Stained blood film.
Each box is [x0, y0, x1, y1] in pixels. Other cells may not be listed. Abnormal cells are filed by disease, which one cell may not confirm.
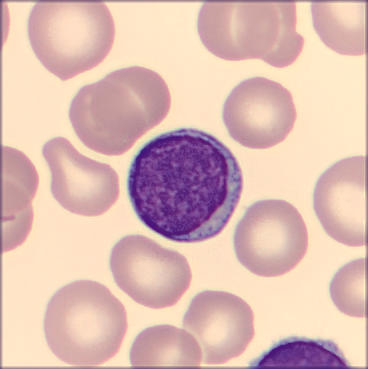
[126, 125, 244, 244]: lymphocyte